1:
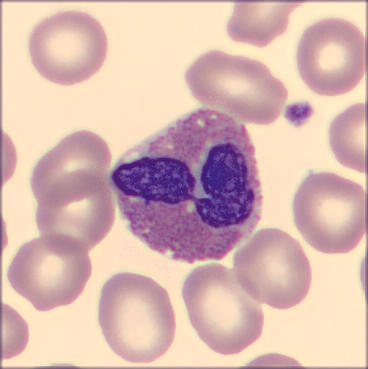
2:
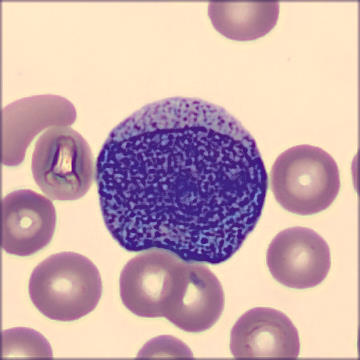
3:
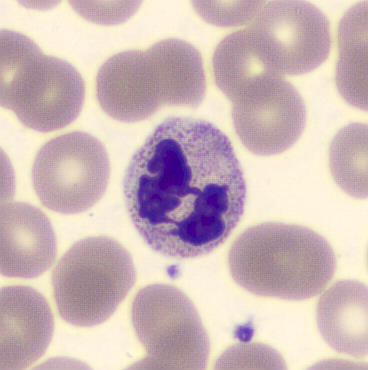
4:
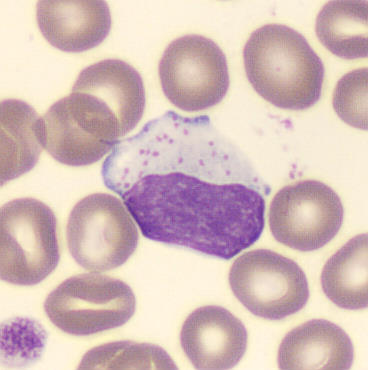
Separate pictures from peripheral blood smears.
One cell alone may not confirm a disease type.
1: eosinophil
2: acute promyelocytic leukemia (AML-M3) cell
3: neutrophil
4: large granular lymphocyte